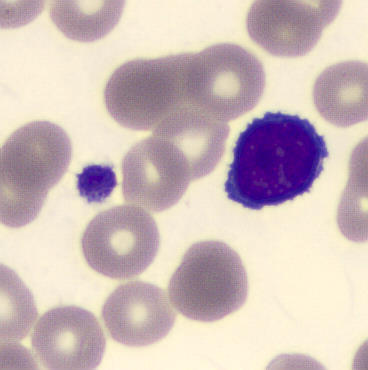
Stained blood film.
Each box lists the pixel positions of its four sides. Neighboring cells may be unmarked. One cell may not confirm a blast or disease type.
left=57, top=141, right=160, bottom=243: giant platelet